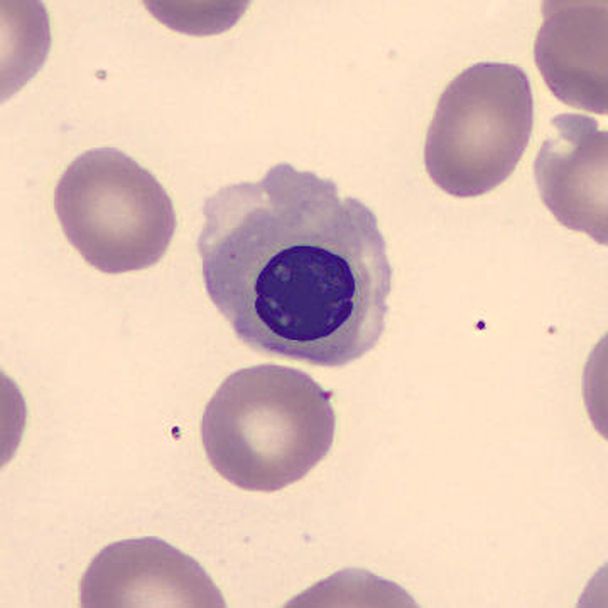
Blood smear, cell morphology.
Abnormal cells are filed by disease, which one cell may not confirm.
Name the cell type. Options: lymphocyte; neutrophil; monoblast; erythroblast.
Erythroblast.